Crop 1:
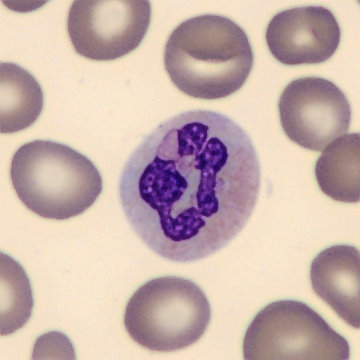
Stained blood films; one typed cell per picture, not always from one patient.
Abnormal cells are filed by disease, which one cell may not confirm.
Neutrophil.
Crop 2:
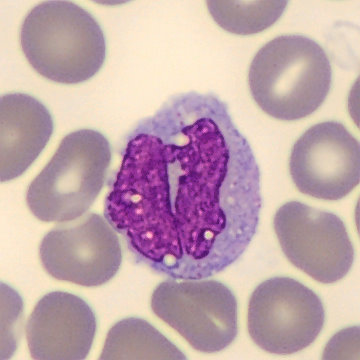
Monocyte.
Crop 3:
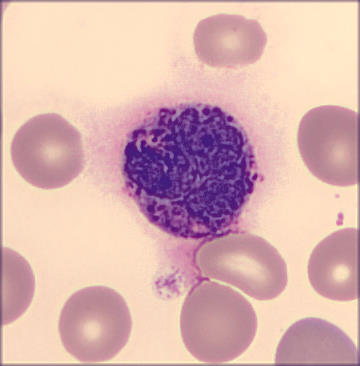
Basophil.
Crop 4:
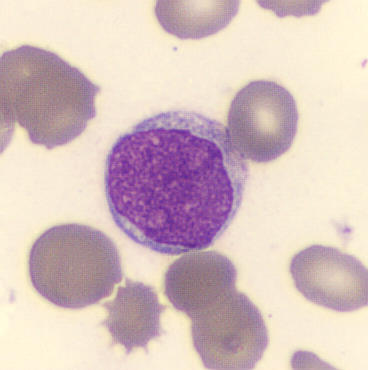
Undifferentiated blast.
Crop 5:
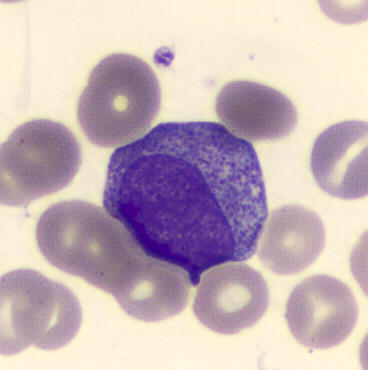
Promyelocyte.
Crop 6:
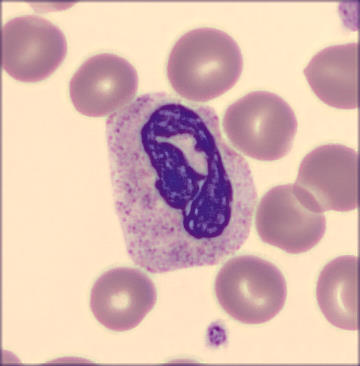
Neutrophil.